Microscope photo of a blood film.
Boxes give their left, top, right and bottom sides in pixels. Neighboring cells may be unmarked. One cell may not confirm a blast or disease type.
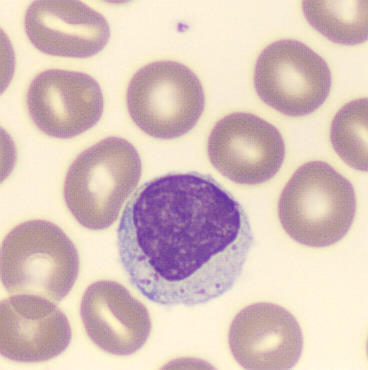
left=116, top=169, right=255, bottom=309: large granular lymphocyte